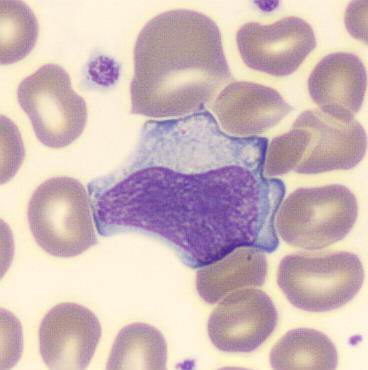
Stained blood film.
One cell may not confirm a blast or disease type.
Hyperbasophilic/activated lymphocyte.